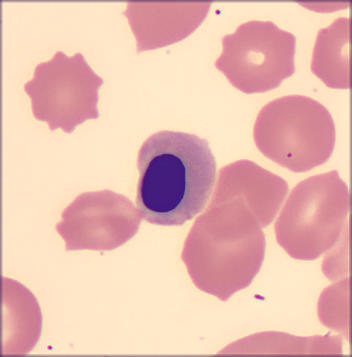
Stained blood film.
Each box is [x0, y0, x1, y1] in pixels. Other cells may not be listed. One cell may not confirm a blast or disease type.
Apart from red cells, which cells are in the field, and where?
Erythroblast: [135, 130, 215, 228]